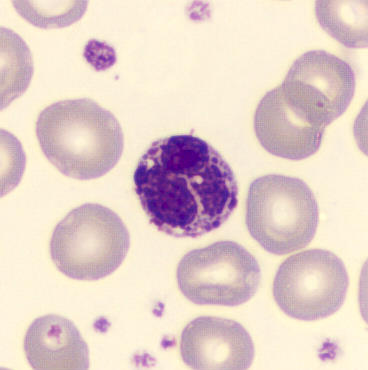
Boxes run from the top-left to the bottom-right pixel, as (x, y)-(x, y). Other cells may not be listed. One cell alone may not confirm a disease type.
Stained blood film.
(132, 132)-(241, 241): basophil